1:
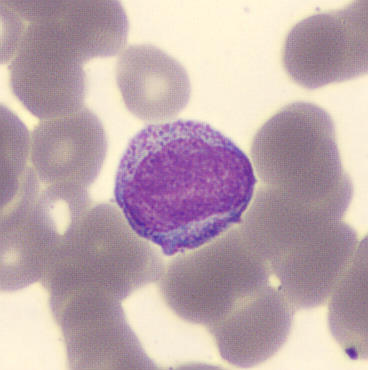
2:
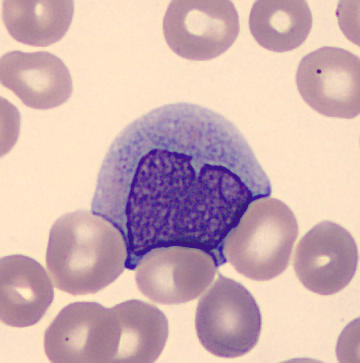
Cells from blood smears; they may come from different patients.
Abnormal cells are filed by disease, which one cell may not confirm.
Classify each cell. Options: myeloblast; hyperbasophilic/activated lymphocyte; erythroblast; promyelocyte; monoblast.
1: myeloblast
2: monoblast